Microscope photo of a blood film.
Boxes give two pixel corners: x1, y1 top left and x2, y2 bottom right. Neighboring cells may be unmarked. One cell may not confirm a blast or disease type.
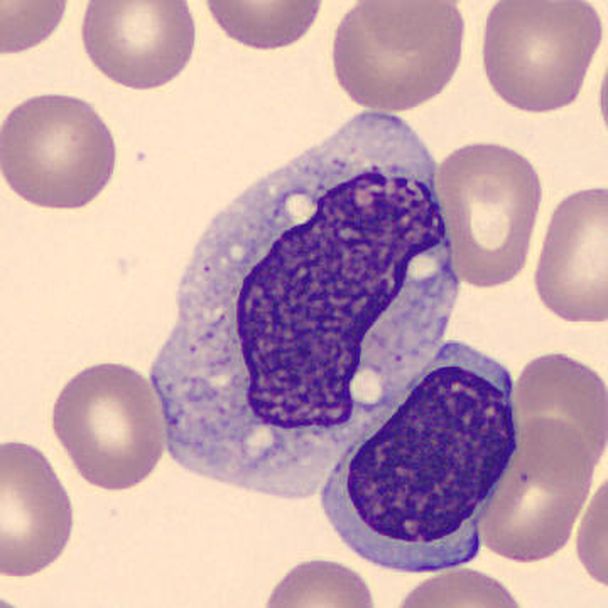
Monocyte: x1=153 y1=104 x2=463 y2=505